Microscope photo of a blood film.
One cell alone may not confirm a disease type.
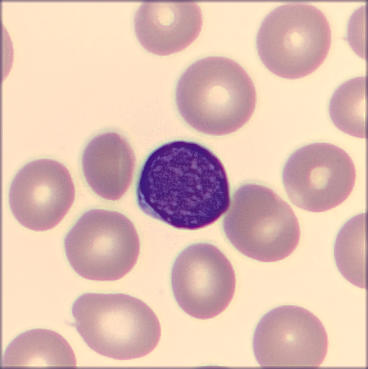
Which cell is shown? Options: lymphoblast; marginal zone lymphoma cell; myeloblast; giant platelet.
Lymphoblast.